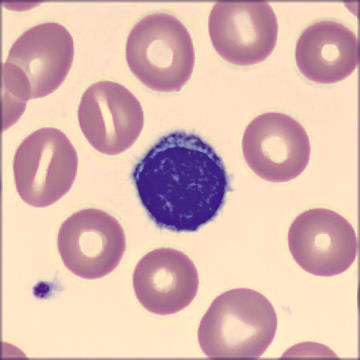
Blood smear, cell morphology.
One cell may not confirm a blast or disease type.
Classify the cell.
Chronic lymphocytic leukemia cell.